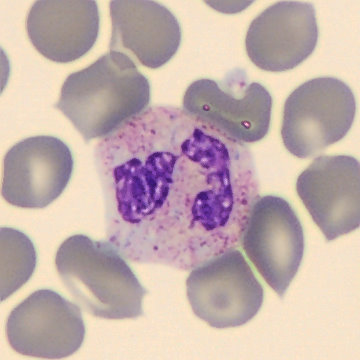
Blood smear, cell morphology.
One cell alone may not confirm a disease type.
Neutrophil.